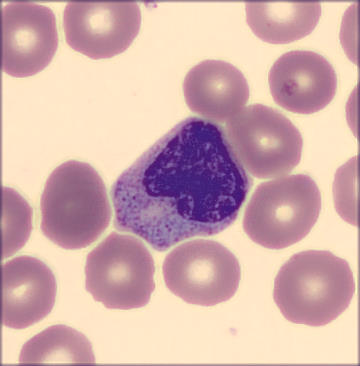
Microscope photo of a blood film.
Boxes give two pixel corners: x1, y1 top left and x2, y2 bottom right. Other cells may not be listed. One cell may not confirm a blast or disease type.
Metamyelocyte: x1=110 y1=117 x2=250 y2=252